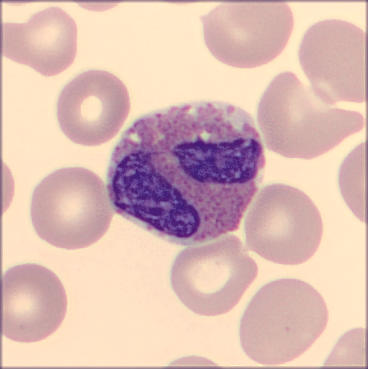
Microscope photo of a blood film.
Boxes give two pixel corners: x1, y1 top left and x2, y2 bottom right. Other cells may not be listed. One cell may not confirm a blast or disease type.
Eosinophil: x1=104 y1=99 x2=265 y2=245